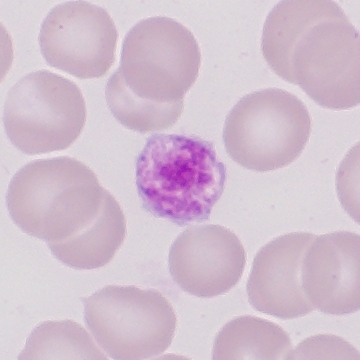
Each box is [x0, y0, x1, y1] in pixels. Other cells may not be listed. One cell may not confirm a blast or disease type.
Blood smear, cell morphology.
Giant platelet: [133, 132, 227, 225]